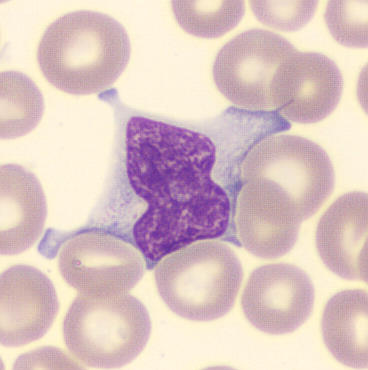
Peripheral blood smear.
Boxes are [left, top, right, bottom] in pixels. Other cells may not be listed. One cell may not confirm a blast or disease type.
Hyperbasophilic/activated lymphocyte: [81, 100, 244, 269]